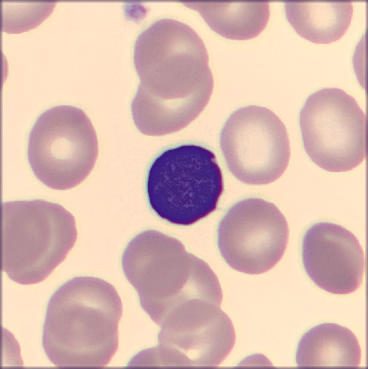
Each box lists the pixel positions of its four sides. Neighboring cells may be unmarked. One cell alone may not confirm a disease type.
Peripheral blood smear.
left=143, top=141, right=224, bottom=225: follicular lymphoma cell